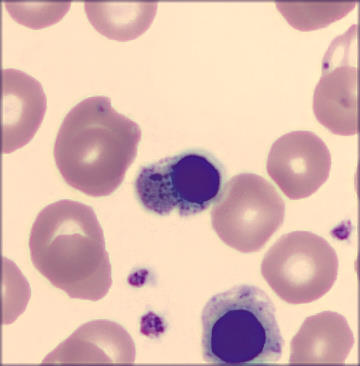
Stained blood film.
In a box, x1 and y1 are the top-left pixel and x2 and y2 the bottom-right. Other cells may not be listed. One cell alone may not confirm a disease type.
x1=132 y1=149 x2=224 y2=217: erythroblast
x1=197 y1=282 x2=286 y2=363: erythroblast